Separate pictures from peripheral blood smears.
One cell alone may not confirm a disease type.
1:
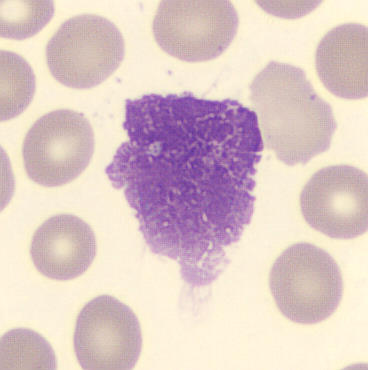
Lysed cell.
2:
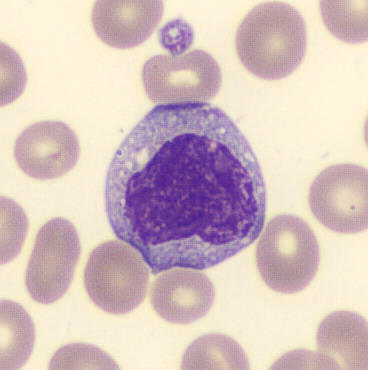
Monocyte.